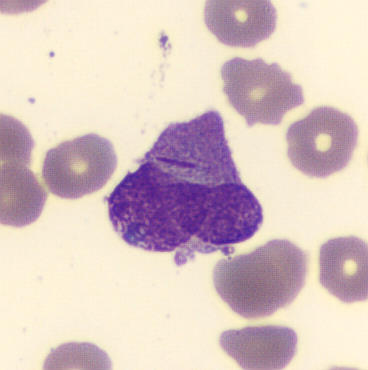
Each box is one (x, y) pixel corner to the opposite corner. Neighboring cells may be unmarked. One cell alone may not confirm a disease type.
Microscope photo of a blood film.
Acute promyelocytic leukemia (AML-M3) cell: (104, 110) to (263, 264)